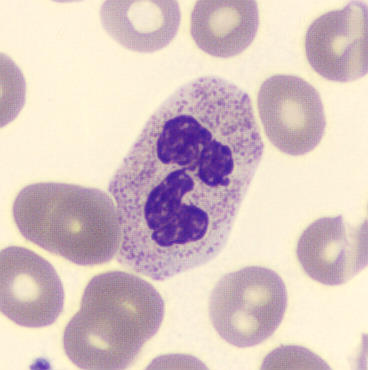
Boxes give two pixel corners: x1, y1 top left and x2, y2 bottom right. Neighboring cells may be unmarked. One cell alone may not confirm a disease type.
Stained blood film.
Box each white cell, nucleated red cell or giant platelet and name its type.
Neutrophil: x1=107 y1=73 x2=265 y2=283